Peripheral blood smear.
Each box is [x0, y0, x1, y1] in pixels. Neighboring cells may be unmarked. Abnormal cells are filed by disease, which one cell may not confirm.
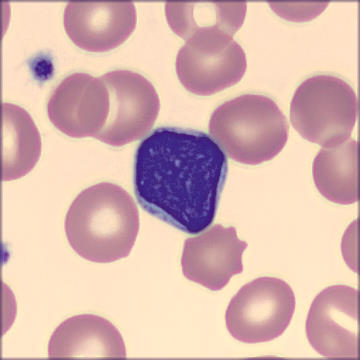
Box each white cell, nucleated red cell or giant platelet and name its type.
Chronic lymphocytic leukemia cell: [132, 124, 227, 233]